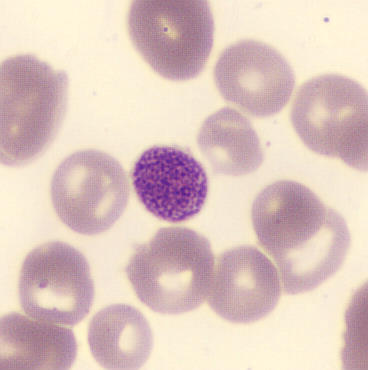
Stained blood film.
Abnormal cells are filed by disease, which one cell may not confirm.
This is a giant platelet.